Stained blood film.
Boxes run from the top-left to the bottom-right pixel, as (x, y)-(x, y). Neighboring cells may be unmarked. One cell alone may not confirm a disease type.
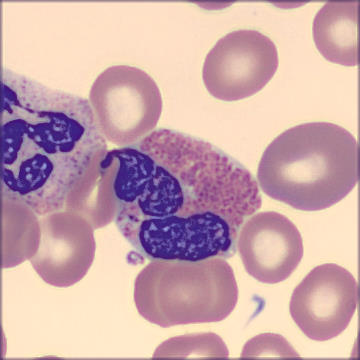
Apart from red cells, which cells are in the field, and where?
Eosinophil: (1, 66)-(108, 219)
Eosinophil: (100, 126)-(260, 263)